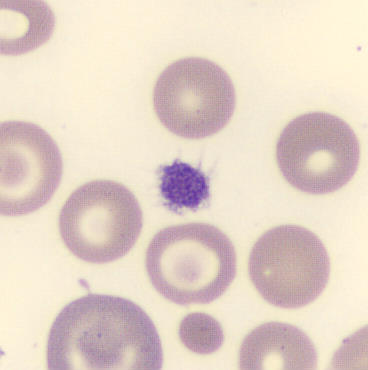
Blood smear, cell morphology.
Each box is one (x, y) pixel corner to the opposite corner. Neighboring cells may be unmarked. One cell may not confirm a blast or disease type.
Giant platelet: (151, 149) to (216, 219)